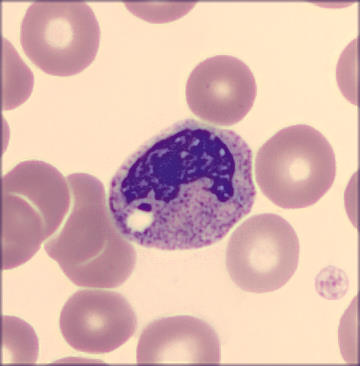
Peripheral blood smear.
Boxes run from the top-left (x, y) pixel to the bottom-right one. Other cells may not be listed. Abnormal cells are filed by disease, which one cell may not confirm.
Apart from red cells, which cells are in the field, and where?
Neutrophil: (107, 118) to (257, 253)